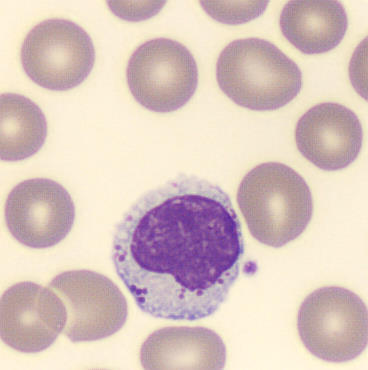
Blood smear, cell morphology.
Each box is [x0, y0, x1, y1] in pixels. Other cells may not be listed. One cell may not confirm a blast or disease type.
Large granular lymphocyte: [109, 173, 245, 324]